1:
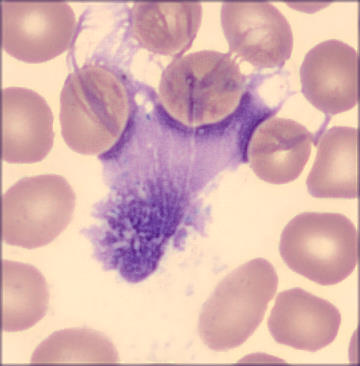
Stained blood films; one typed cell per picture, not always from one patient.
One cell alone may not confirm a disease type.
Lysed cell.
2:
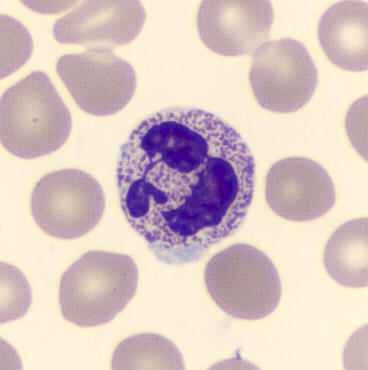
Neutrophil.